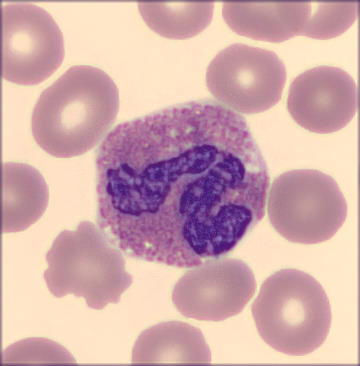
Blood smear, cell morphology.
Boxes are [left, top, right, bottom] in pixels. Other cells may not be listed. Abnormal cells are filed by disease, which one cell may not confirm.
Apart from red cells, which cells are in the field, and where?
Eosinophil: [92, 98, 270, 270]